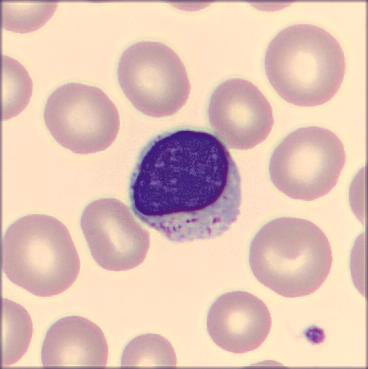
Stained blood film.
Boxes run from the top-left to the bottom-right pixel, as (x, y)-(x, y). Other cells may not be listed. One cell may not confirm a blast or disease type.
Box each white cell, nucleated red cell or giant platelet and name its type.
Large granular lymphocyte: (128, 126)-(242, 242)